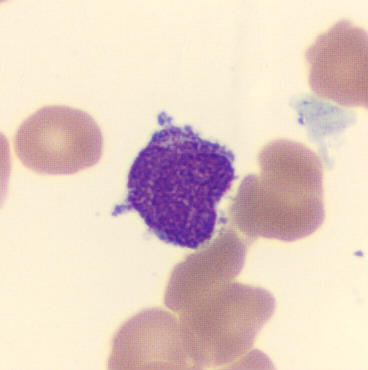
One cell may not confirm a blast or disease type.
Stained blood film.
Classified as an acute promyelocytic leukemia (AML-M3) cell.